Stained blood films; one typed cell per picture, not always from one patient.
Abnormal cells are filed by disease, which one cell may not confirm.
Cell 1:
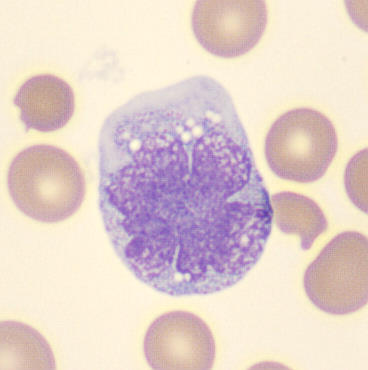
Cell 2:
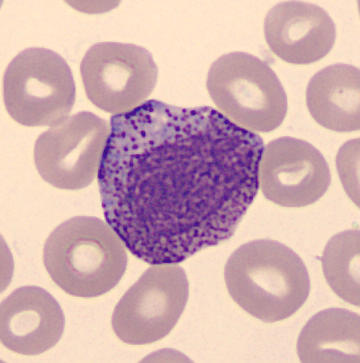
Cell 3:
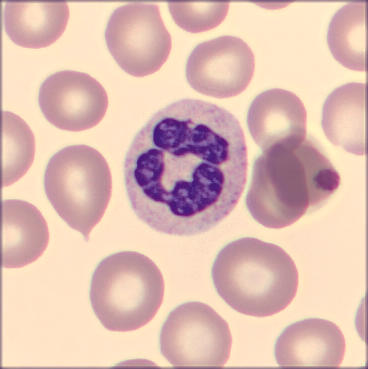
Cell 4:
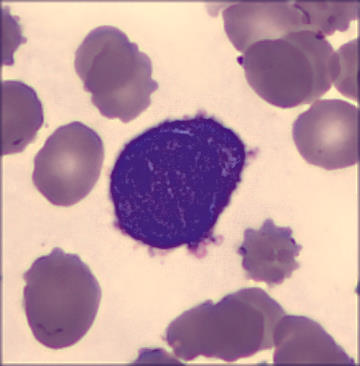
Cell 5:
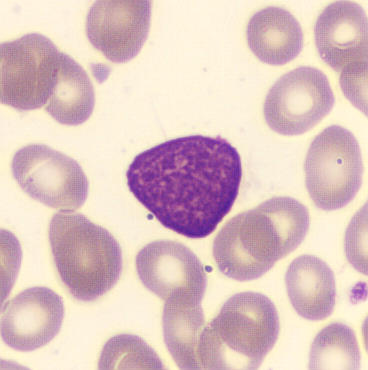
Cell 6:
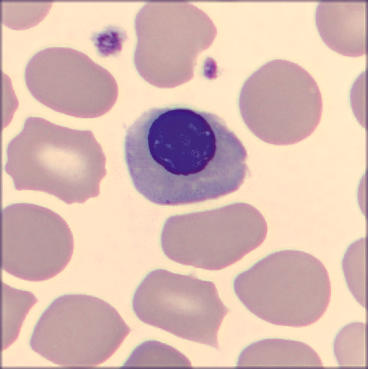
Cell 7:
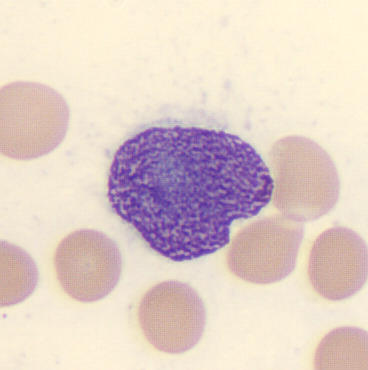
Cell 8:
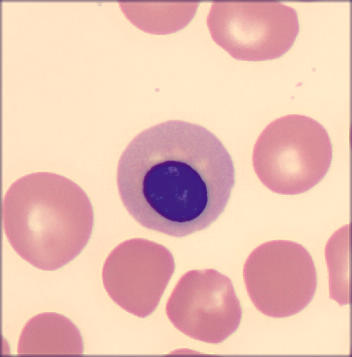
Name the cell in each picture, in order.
Cell 1: monocyte
Cell 2: promyelocyte
Cell 3: neutrophil
Cell 4: acute promyelocytic leukemia (AML-M3) cell
Cell 5: lymphoblast
Cell 6: erythroblast
Cell 7: lysed cell
Cell 8: erythroblast